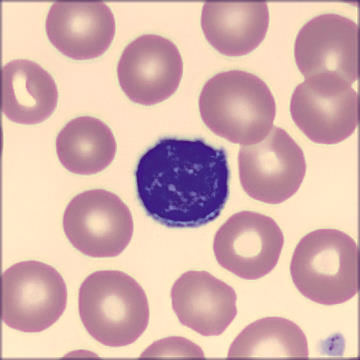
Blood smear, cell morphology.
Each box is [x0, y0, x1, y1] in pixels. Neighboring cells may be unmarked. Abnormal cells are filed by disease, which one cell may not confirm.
Chronic lymphocytic leukemia cell: [133, 132, 232, 230]